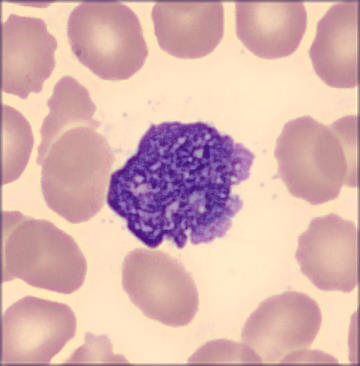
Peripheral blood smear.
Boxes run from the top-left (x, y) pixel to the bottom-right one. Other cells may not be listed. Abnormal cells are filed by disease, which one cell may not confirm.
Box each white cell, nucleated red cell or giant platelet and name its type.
Lysed cell: (103, 118) to (252, 251)